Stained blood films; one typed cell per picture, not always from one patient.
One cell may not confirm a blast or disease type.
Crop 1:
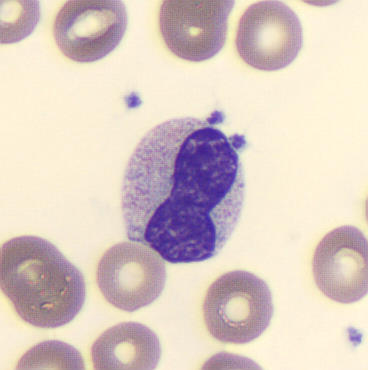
Metamyelocyte.
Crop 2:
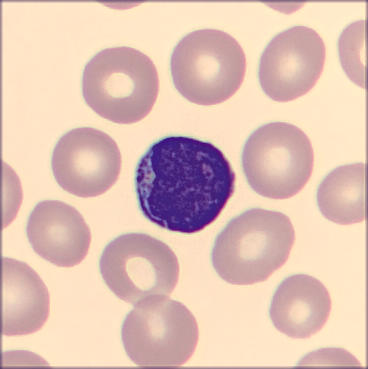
Lymphocyte.
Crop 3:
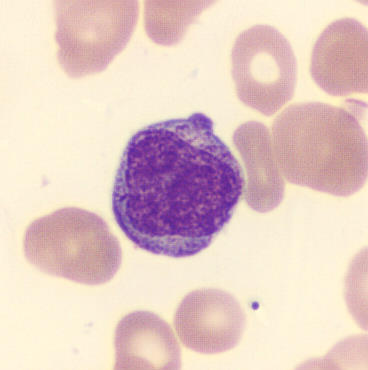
Acute promyelocytic leukemia (AML-M3) cell.
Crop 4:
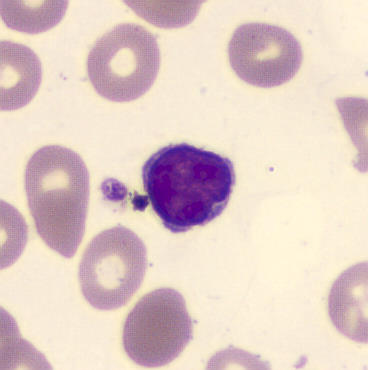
Lymphocyte.